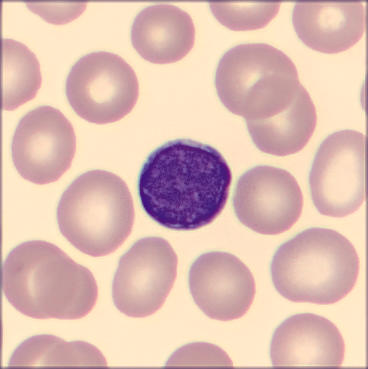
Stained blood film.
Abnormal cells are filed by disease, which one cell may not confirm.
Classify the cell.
The cell is a lymphocyte.